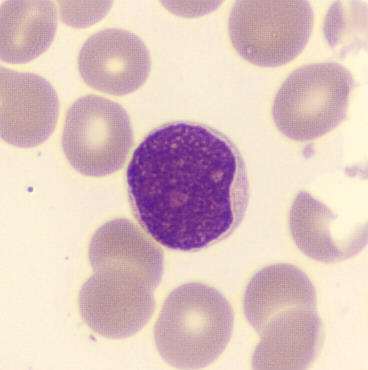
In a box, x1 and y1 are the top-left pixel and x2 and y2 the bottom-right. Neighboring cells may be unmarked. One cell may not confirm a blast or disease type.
Microscope photo of a blood film.
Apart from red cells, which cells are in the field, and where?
Myeloblast: x1=125 y1=118 x2=251 y2=252